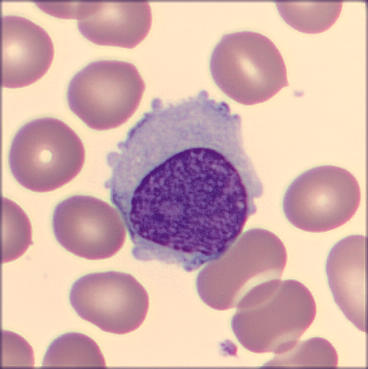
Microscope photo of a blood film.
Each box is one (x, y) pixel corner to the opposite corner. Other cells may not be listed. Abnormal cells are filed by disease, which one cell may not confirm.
Hyperbasophilic/activated lymphocyte: (104, 91) to (261, 272)